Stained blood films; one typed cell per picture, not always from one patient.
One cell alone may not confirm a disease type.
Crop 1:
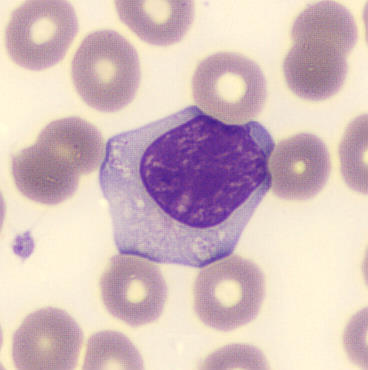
Hyperbasophilic/activated lymphocyte.
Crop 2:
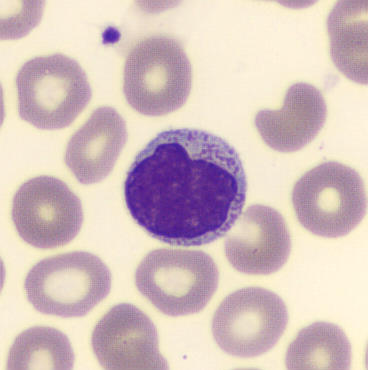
Large granular lymphocyte.